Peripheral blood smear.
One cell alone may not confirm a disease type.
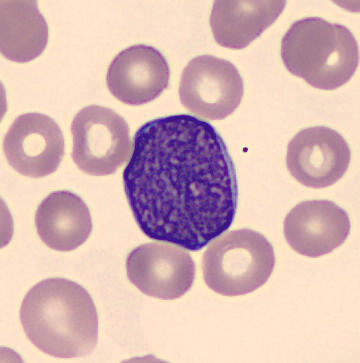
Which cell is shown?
Lymphoblast.